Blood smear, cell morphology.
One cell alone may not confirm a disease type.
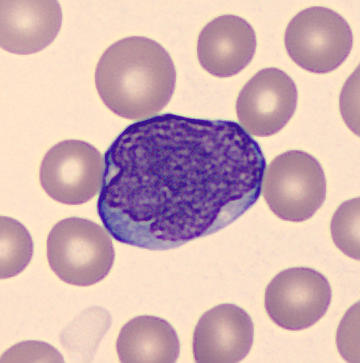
Cell type: lymphoblast.